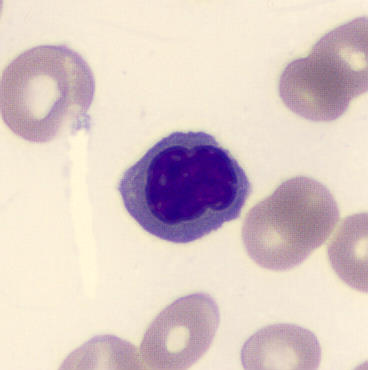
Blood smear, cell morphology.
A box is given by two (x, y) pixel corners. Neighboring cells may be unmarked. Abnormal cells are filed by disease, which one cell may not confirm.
Erythroblast: (117, 127)-(253, 246)